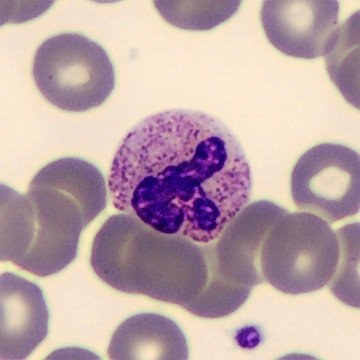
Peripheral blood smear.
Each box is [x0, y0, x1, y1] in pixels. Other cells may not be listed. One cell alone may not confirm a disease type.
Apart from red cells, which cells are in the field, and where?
Neutrophil: [107, 105, 253, 243]